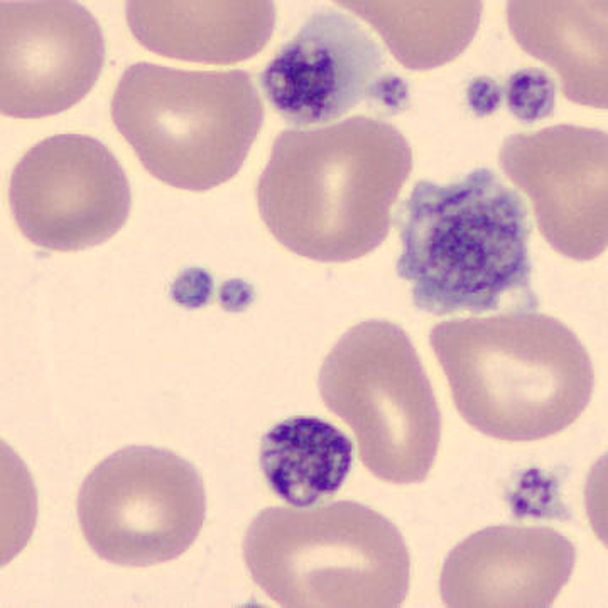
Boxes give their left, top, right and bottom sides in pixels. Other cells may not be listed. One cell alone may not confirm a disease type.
Blood smear, cell morphology.
left=394, top=168, right=533, bottom=318: giant platelet